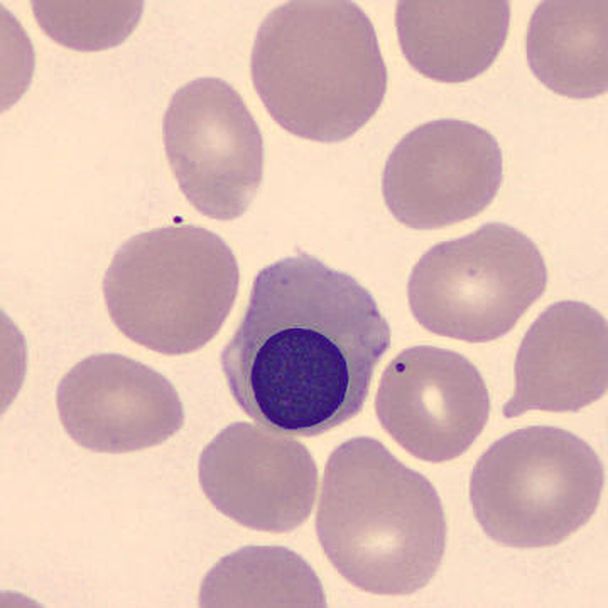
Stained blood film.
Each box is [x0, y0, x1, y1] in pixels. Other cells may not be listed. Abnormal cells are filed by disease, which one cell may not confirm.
[223, 253, 390, 434]: erythroblast